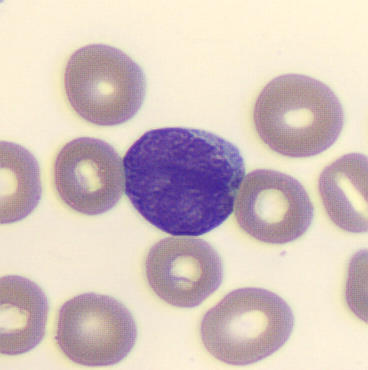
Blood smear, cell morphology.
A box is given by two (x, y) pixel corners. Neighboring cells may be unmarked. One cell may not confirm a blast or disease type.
(120, 121)-(246, 238): myeloblast